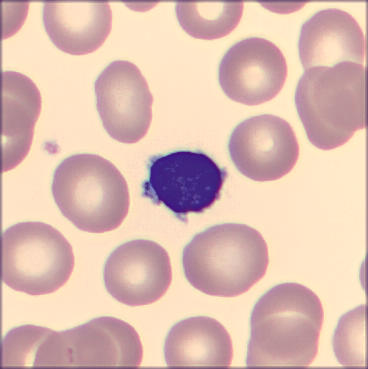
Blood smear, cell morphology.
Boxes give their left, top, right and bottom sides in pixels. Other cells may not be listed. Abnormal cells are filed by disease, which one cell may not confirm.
Lymphocyte: left=141, top=146, right=226, bottom=219